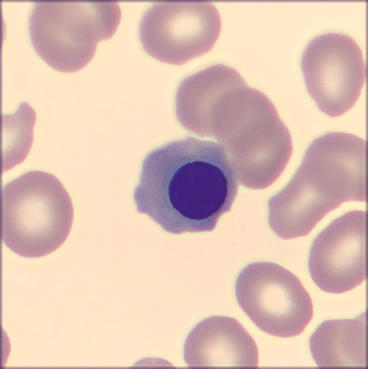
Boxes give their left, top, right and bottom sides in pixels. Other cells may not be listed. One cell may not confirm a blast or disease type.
Microscope photo of a blood film.
Erythroblast: left=133, top=136, right=237, bottom=235